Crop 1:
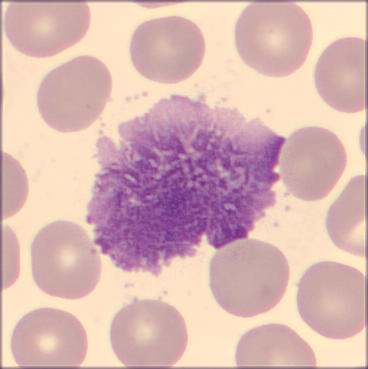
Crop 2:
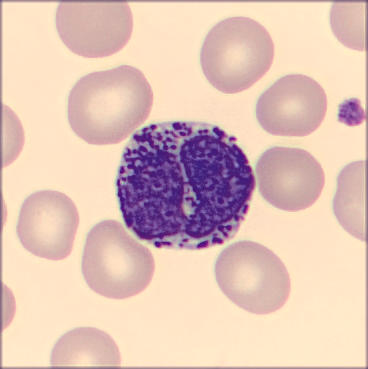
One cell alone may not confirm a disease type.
Separate pictures from peripheral blood smears.
Crop 1: lysed cell
Crop 2: basophil